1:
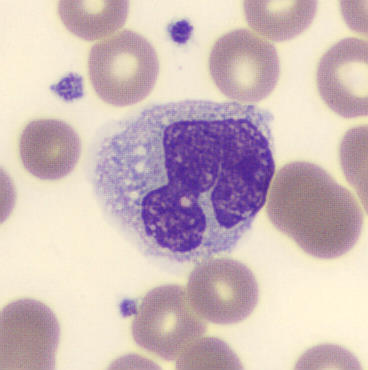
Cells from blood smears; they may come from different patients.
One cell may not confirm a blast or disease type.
Monocyte.
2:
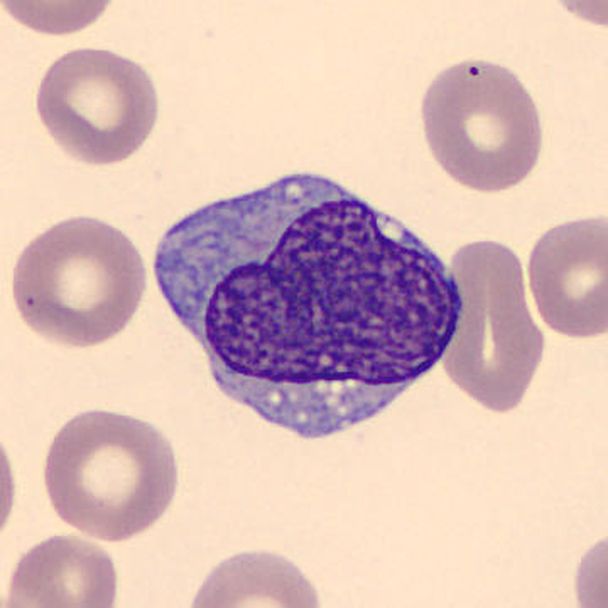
Monoblast.
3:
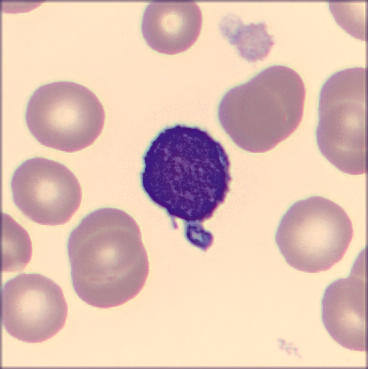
Chronic lymphocytic leukemia cell.
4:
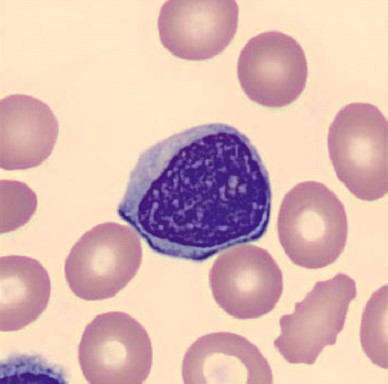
Lymphocyte.
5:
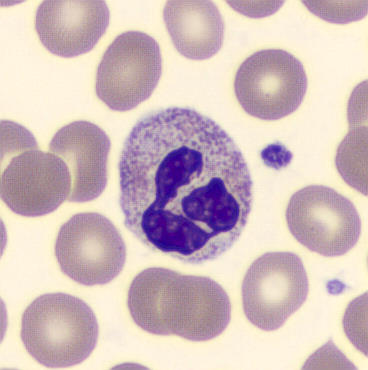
Neutrophil.
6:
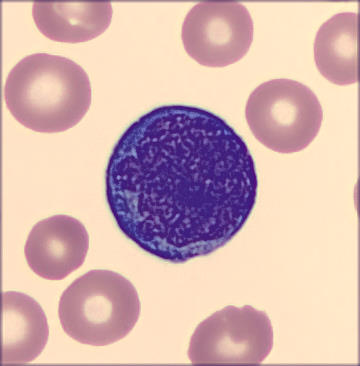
Hyperbasophilic/activated lymphocyte.
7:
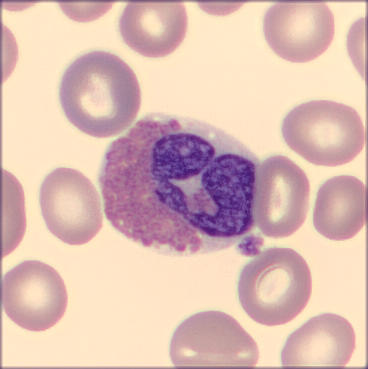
Eosinophil.
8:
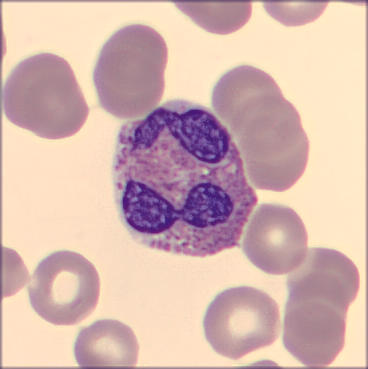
Eosinophil.